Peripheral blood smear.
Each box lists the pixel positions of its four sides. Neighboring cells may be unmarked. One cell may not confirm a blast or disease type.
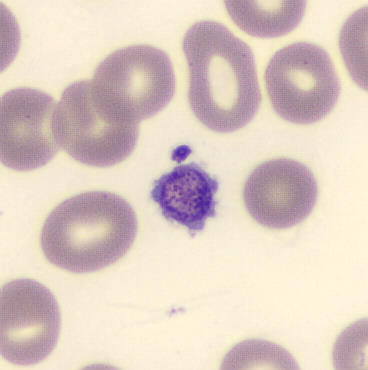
Giant platelet: left=149, top=158, right=221, bottom=235